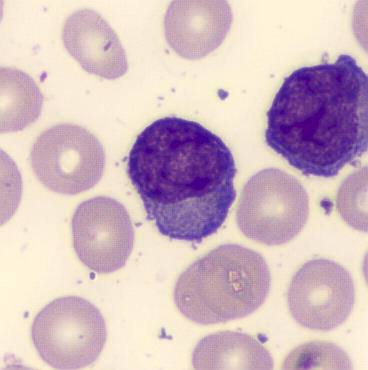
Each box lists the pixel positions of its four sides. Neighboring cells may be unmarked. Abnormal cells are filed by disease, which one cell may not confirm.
Peripheral blood smear.
left=126, top=113, right=239, bottom=242: lymphocyte
left=263, top=50, right=368, bottom=178: lymphoblast